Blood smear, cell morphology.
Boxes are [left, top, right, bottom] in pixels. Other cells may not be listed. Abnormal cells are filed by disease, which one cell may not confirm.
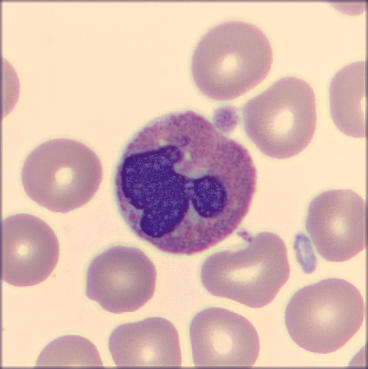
Eosinophil: [110, 108, 256, 257]